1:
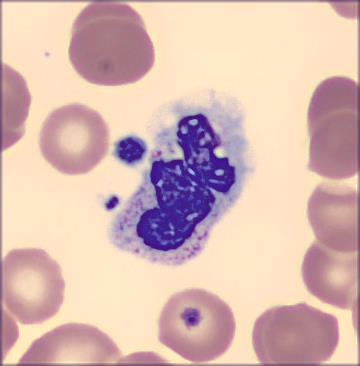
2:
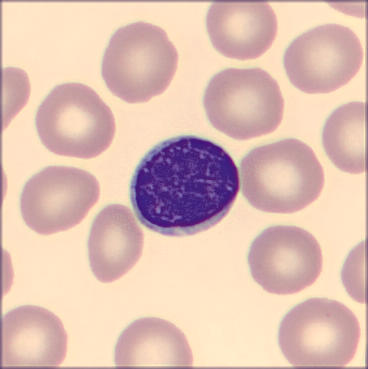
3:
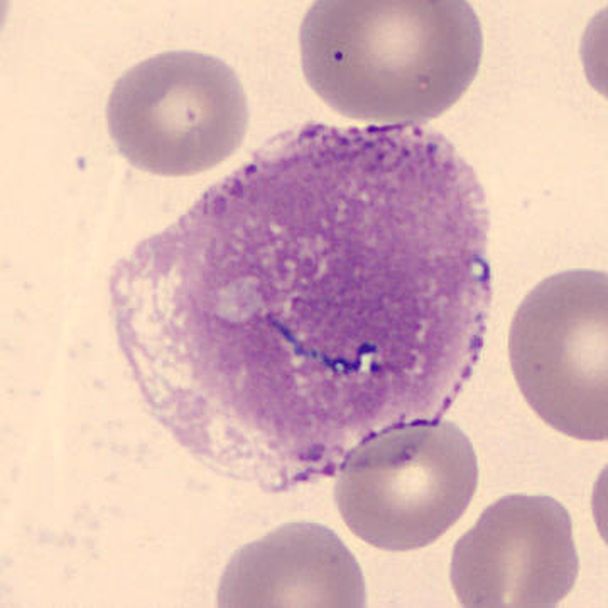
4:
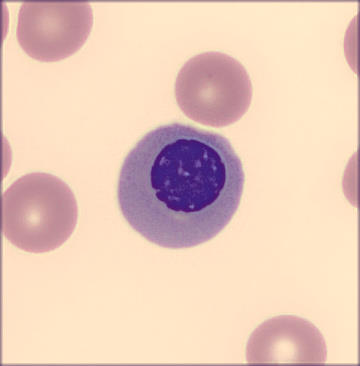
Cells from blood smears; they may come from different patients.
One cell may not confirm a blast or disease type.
1: neutrophil
2: chronic lymphocytic leukemia cell
3: lysed cell
4: erythroblast